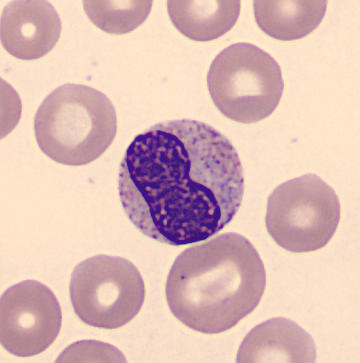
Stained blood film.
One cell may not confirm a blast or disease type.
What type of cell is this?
The cell is a metamyelocyte.